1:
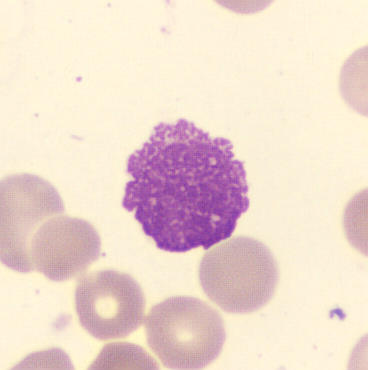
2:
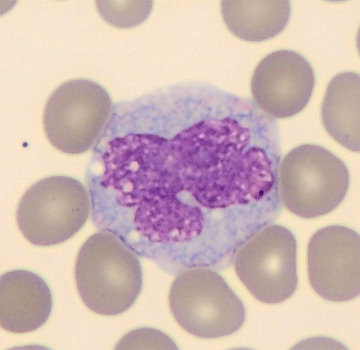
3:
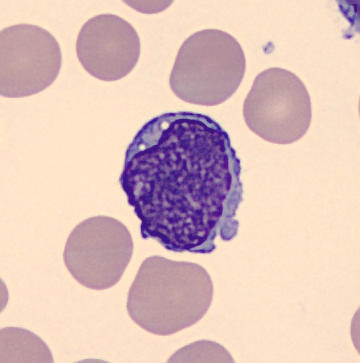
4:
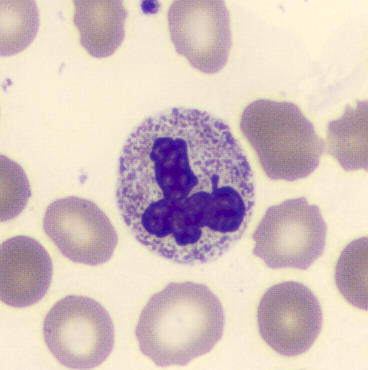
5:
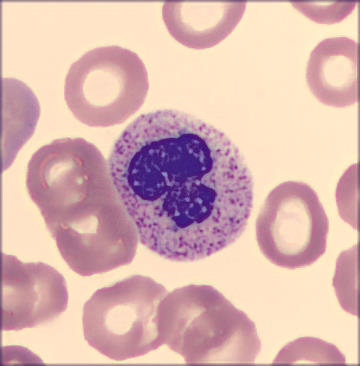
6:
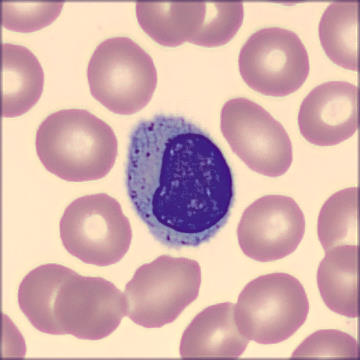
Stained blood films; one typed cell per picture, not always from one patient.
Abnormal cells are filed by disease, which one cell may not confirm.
1: lysed cell
2: monocyte
3: mantle cell lymphoma cell
4: neutrophil
5: neutrophil
6: large granular lymphocyte